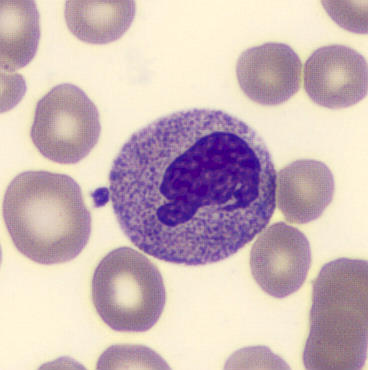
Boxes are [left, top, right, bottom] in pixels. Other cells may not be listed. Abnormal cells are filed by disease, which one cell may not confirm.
Blood smear, cell morphology.
[107, 104, 279, 269]: neutrophil